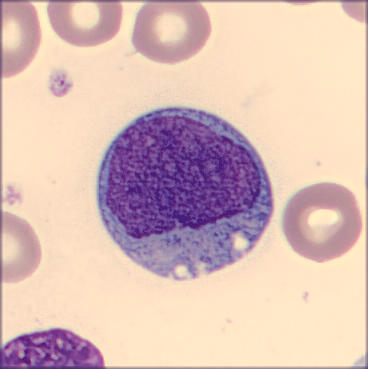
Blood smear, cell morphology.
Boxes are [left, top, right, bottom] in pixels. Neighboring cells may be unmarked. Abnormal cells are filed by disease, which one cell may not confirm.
Monoblast: [92, 104, 275, 282]